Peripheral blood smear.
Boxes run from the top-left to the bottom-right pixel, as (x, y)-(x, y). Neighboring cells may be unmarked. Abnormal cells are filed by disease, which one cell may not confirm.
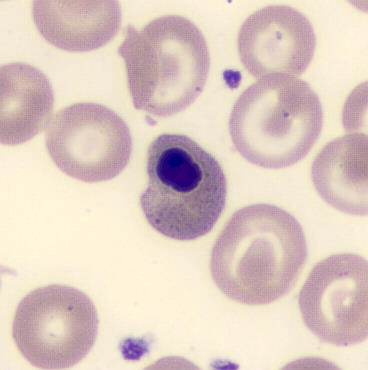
Erythroblast: (138, 132)-(228, 242)